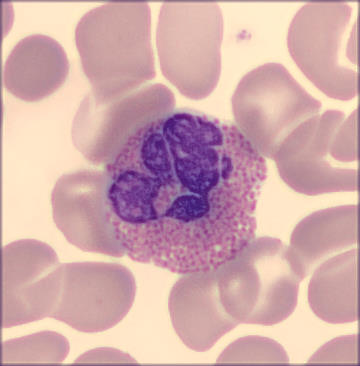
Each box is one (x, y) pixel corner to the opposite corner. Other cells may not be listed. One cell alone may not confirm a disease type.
Microscope photo of a blood film.
Eosinophil: (102, 106) to (266, 280)